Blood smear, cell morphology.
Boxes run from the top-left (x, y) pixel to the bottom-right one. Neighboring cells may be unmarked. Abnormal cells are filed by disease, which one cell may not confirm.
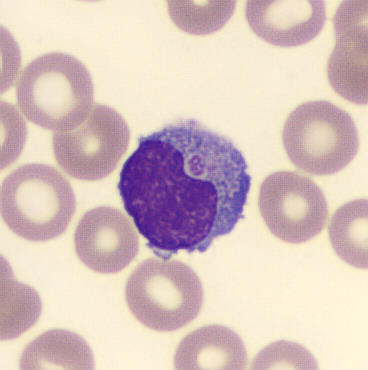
Hyperbasophilic/activated lymphocyte: (116, 118) to (254, 261)